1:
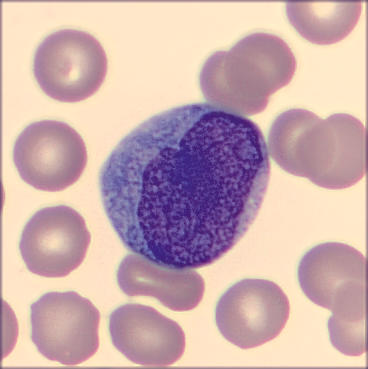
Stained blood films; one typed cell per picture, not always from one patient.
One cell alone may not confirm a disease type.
Monoblast.
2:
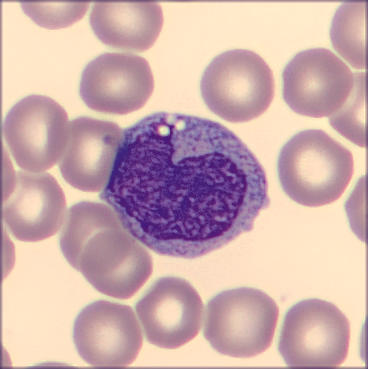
Monocyte.
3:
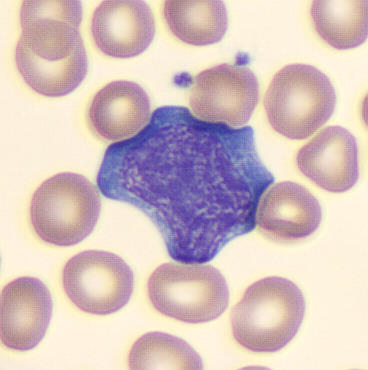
Hyperbasophilic/activated lymphocyte.
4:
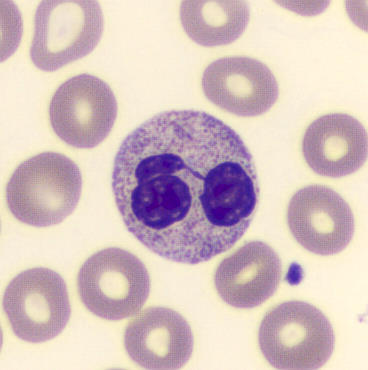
Neutrophil.
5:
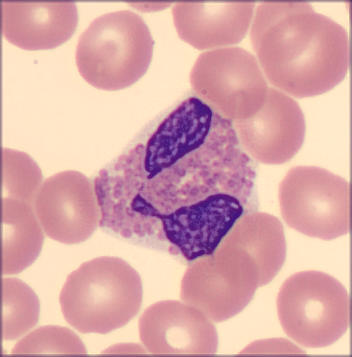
Eosinophil.
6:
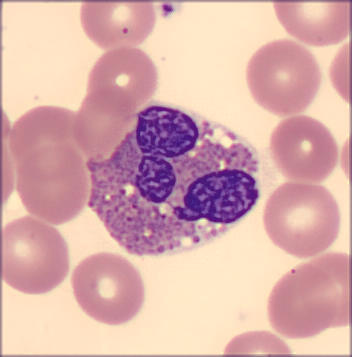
Eosinophil.